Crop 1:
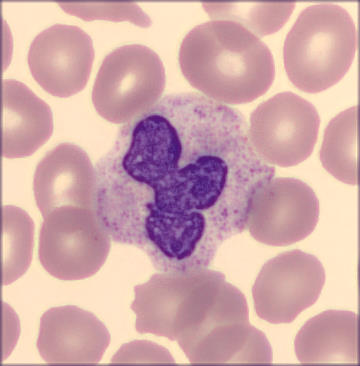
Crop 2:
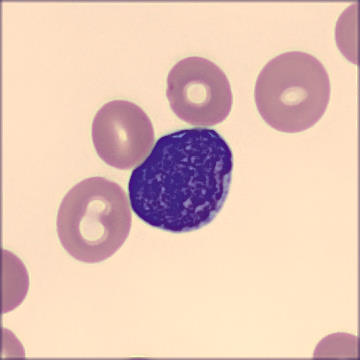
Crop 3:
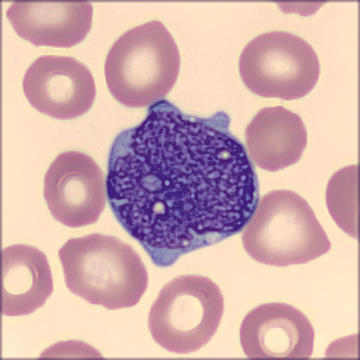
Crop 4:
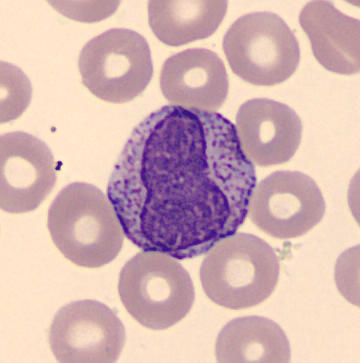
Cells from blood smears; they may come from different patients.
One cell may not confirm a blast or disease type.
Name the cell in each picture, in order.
Crop 1: neutrophil
Crop 2: lymphoblast
Crop 3: undifferentiated blast
Crop 4: metamyelocyte